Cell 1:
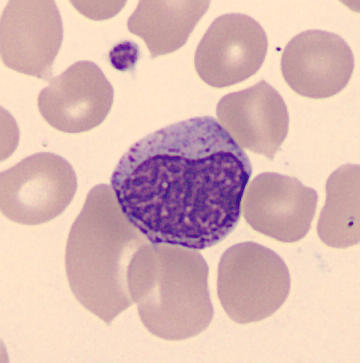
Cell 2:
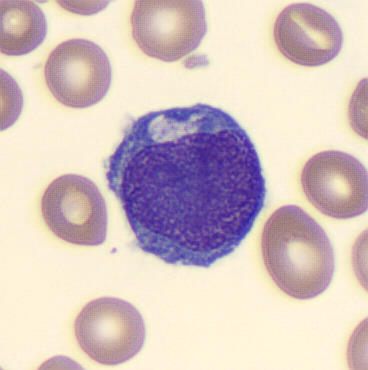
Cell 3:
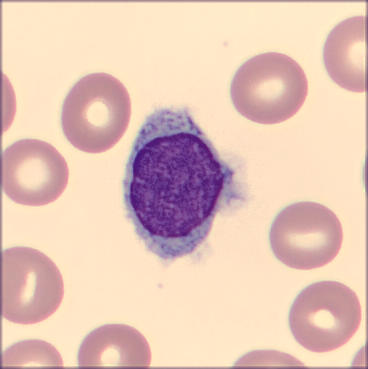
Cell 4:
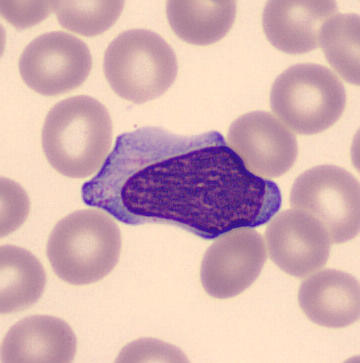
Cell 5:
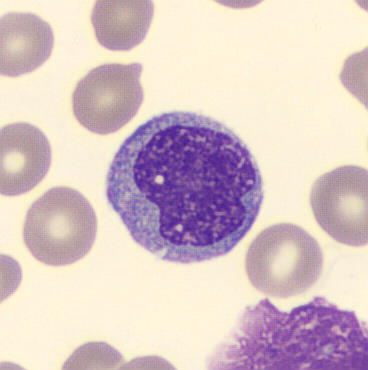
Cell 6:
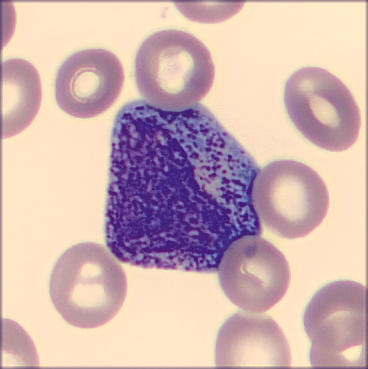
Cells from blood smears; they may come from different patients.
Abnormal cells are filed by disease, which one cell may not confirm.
Cell 1: myelocyte
Cell 2: monoblast
Cell 3: marginal zone lymphoma cell
Cell 4: hyperbasophilic/activated lymphocyte
Cell 5: monocyte
Cell 6: promyelocyte